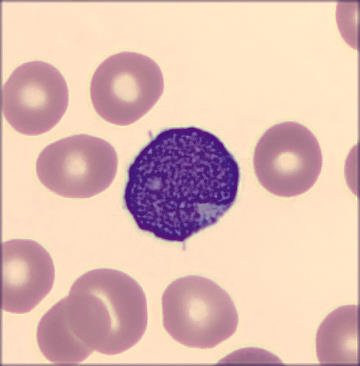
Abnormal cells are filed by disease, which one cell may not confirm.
Stained blood film.
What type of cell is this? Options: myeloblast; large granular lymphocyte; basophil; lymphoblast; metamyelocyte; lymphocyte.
This is a lymphoblast.